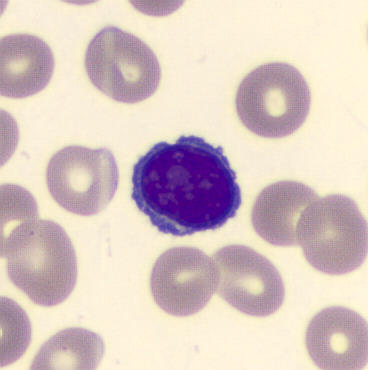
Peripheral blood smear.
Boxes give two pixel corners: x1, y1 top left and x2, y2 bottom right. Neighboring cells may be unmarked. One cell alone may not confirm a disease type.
x1=129 y1=131 x2=243 y2=239: lymphocyte